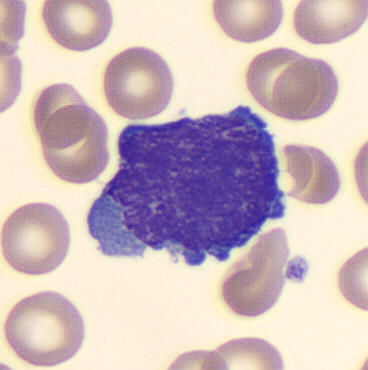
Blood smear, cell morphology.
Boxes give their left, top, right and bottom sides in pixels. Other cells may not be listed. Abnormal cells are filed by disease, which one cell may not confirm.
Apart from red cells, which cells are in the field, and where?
Mantle cell lymphoma cell: left=82, top=103, right=287, bottom=268